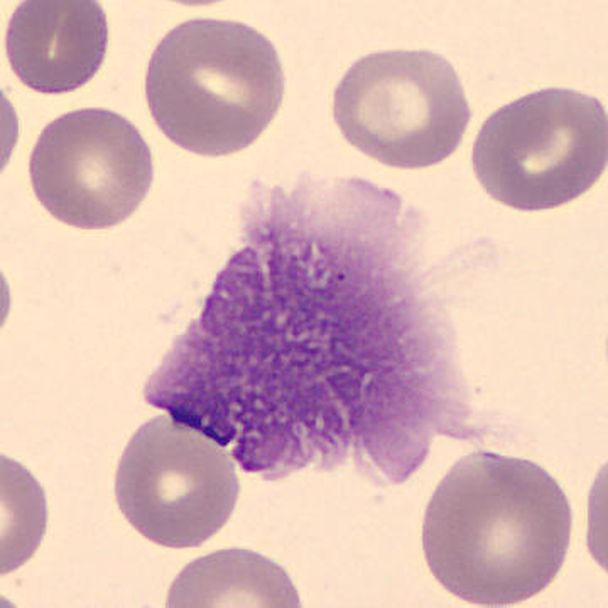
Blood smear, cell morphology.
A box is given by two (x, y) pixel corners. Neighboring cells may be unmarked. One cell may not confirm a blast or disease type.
Lysed cell: (145, 174)-(468, 486)